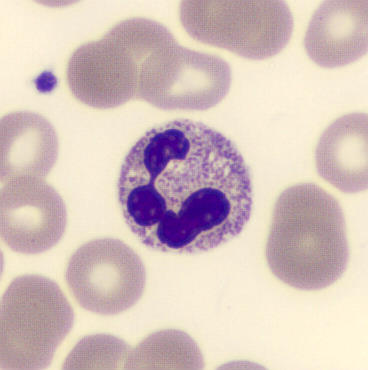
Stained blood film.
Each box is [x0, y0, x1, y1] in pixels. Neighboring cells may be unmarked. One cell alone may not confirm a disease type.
[116, 117, 255, 258]: neutrophil